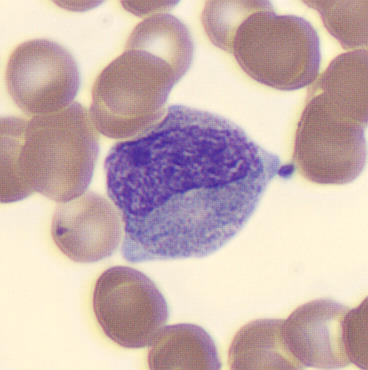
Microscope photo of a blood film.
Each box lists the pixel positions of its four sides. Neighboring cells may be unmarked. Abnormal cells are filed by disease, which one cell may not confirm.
left=102, top=102, right=279, bottom=267: metamyelocyte